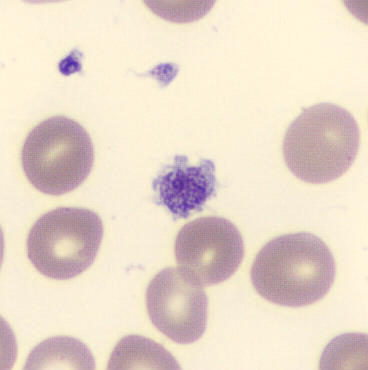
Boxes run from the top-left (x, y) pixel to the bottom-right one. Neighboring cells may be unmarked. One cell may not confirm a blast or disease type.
Stained blood film.
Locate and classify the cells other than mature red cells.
Giant platelet: (129, 145) to (228, 215)